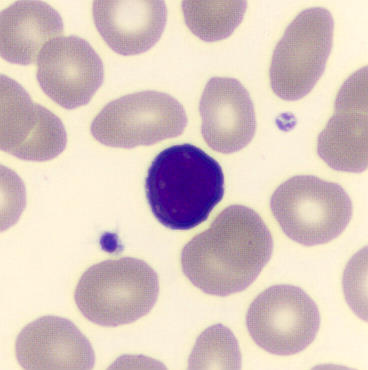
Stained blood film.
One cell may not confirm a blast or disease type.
Cell type: chronic lymphocytic leukemia cell.